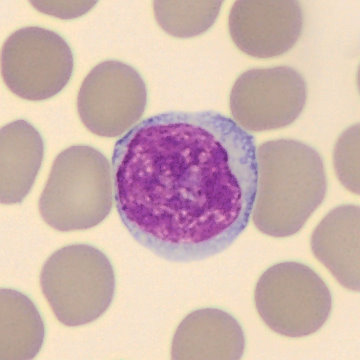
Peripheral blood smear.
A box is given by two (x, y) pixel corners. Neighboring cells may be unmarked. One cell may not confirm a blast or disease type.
Chronic lymphocytic leukemia cell: (108, 105)-(261, 264)